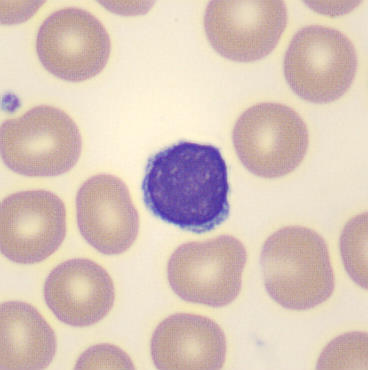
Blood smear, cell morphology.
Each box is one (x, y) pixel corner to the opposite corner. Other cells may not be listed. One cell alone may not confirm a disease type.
Chronic lymphocytic leukemia cell: (140, 136) to (232, 235)